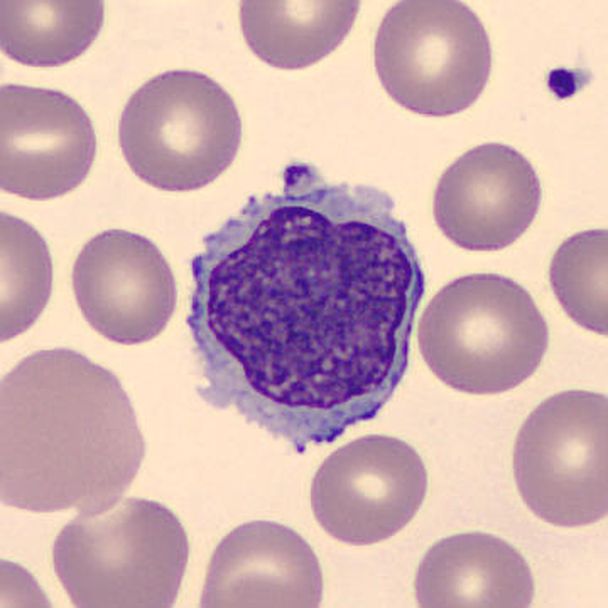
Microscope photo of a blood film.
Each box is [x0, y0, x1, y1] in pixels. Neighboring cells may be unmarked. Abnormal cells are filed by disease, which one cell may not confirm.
Marginal zone lymphoma cell: [184, 166, 427, 450]